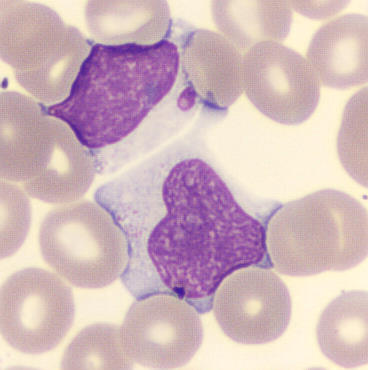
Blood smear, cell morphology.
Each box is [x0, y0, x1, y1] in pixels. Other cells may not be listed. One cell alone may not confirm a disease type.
Hyperbasophilic/activated lymphocyte: [49, 19, 199, 137]
Hyperbasophilic/activated lymphocyte: [95, 140, 266, 315]